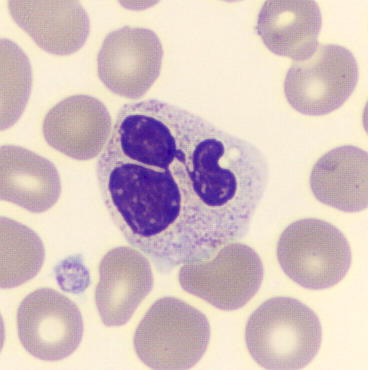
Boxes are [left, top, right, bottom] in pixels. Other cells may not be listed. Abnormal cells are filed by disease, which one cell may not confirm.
Blood smear, cell morphology.
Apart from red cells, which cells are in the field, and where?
Neutrophil: [97, 96, 266, 269]